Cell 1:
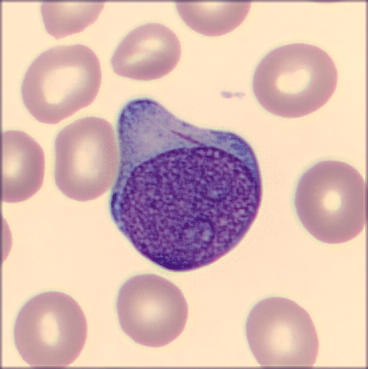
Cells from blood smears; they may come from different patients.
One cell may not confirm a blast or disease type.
Myeloblast.
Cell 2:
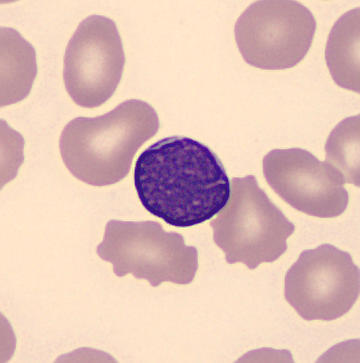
Follicular lymphoma cell.
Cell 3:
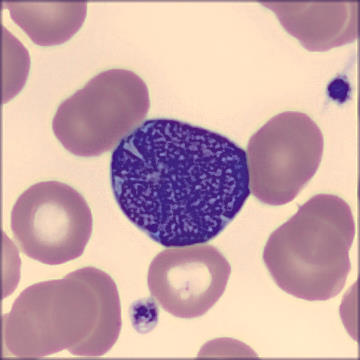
Undifferentiated blast.
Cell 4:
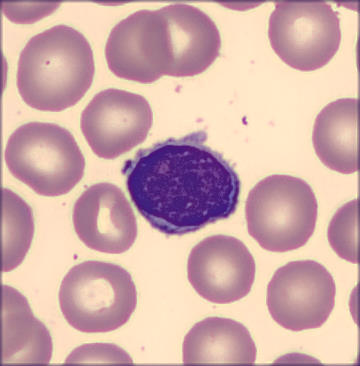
Large granular lymphocyte.
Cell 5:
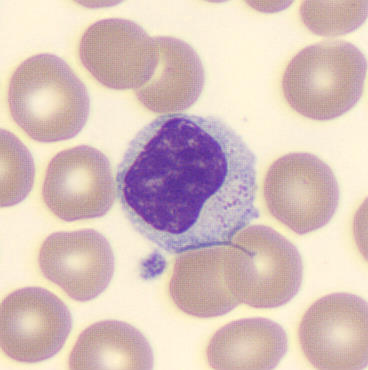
Large granular lymphocyte.
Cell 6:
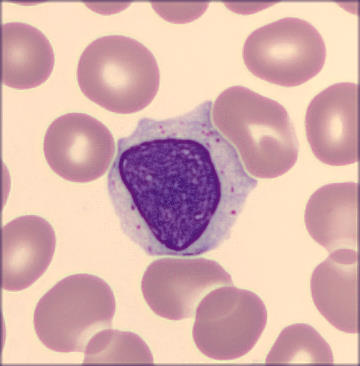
Large granular lymphocyte.